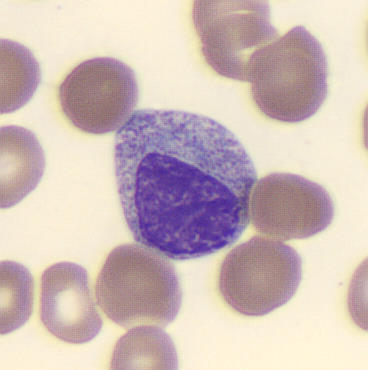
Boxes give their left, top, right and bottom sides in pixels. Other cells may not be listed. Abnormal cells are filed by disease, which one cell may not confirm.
Peripheral blood smear.
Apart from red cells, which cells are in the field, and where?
Myelocyte: left=110, top=103, right=259, bottom=261